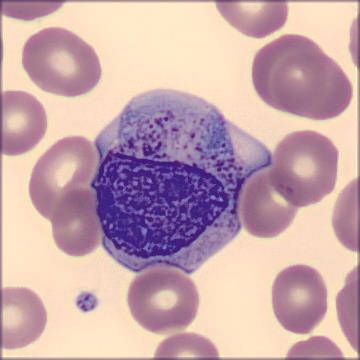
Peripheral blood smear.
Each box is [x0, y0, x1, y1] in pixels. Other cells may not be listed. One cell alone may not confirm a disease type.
[89, 87, 252, 277]: acute promyelocytic leukemia (AML-M3) cell